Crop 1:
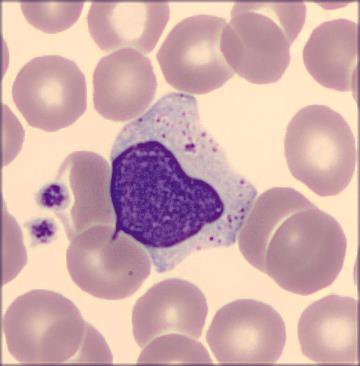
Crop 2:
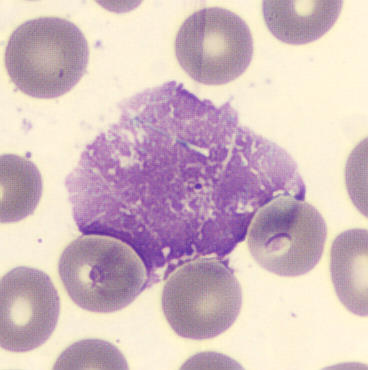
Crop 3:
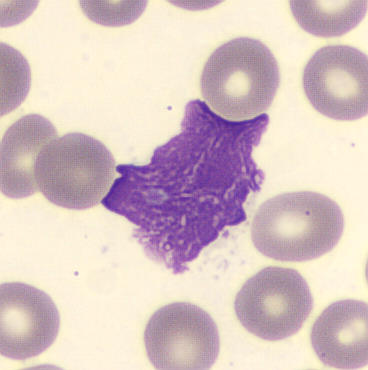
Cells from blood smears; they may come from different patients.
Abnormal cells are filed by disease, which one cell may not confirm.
Crop 1: large granular lymphocyte
Crop 2: lysed cell
Crop 3: lysed cell